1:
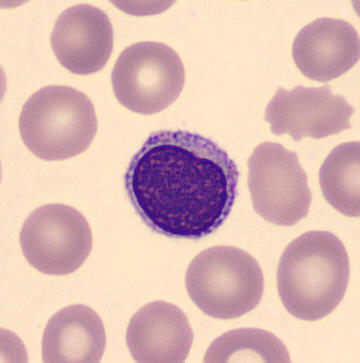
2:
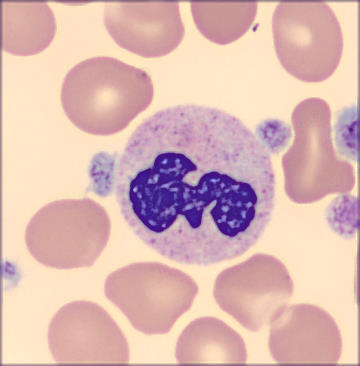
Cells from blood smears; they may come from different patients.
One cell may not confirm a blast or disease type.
1: chronic lymphocytic leukemia cell
2: neutrophil